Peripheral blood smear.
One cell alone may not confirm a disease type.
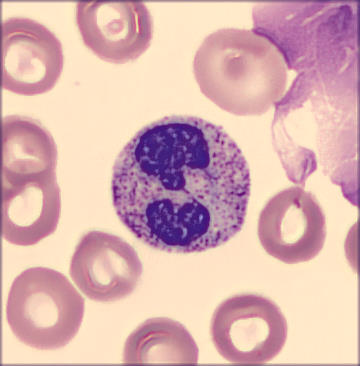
Cell type: neutrophil.